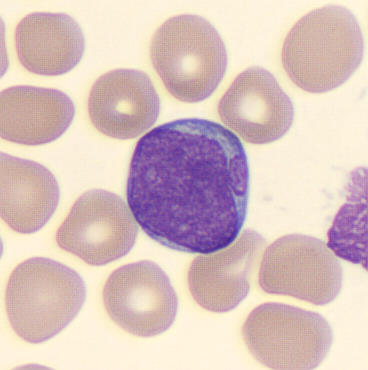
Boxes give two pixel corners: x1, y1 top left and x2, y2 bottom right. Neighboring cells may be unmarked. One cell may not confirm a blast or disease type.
Blood smear, cell morphology.
x1=124 y1=115 x2=254 y2=256: mantle cell lymphoma cell
x1=326 y1=156 x2=368 y2=278: mantle cell lymphoma cell